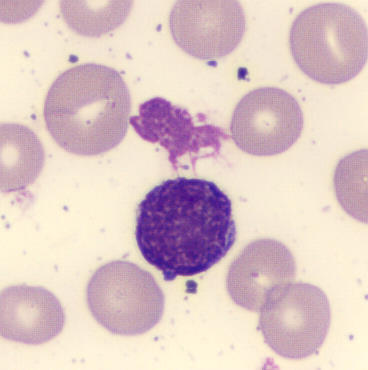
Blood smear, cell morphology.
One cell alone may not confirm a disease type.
This is a lymphoblast.